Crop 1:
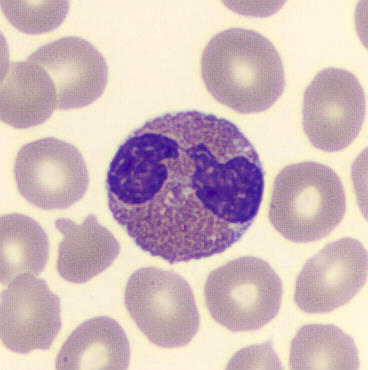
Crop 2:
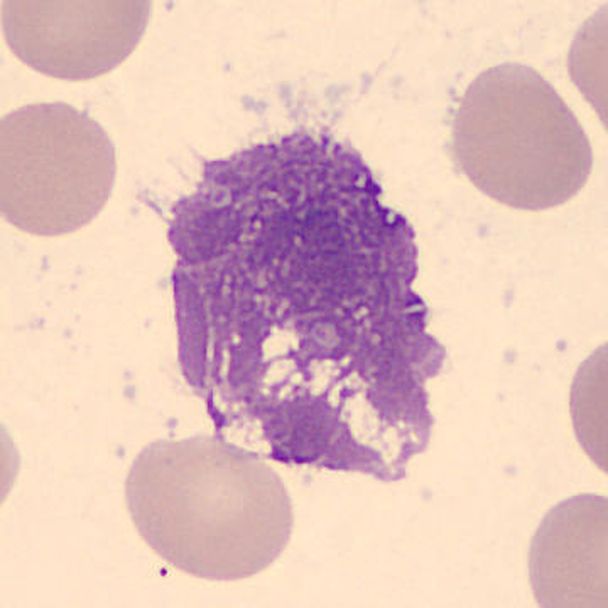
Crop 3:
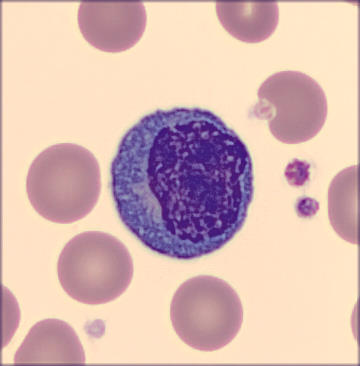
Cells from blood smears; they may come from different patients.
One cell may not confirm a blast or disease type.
Crop 1: eosinophil
Crop 2: lysed cell
Crop 3: hyperbasophilic/activated lymphocyte